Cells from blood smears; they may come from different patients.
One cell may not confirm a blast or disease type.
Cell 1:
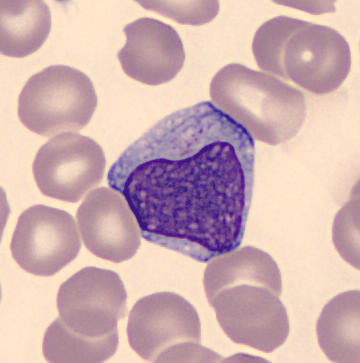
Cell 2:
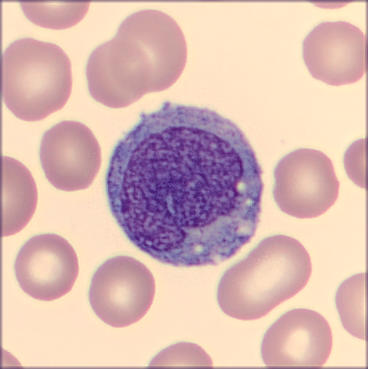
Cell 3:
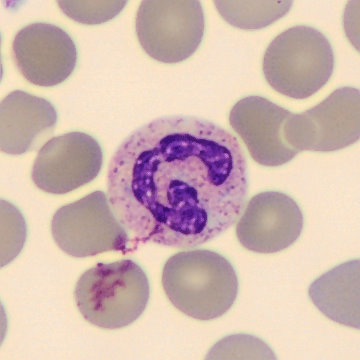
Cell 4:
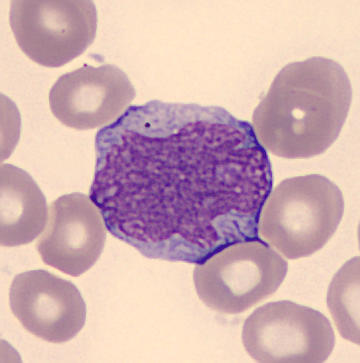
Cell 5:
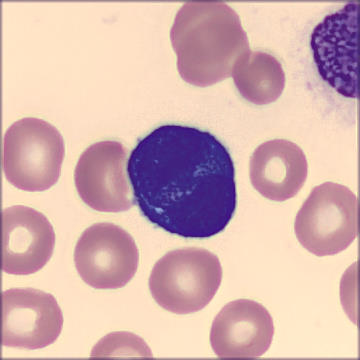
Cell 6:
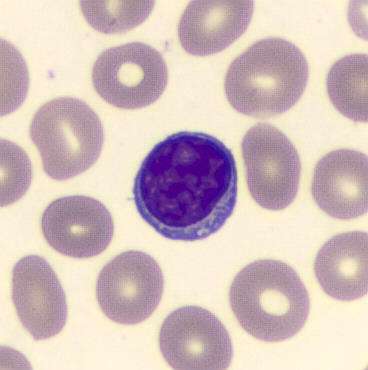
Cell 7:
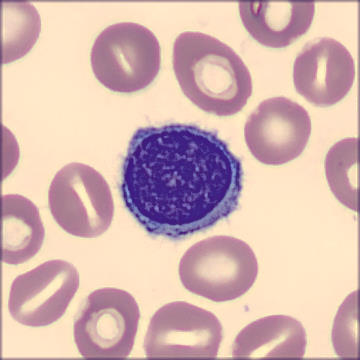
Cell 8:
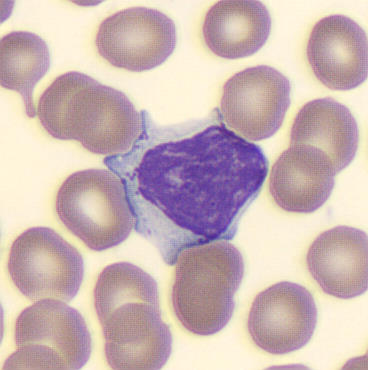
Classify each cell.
Cell 1: hyperbasophilic/activated lymphocyte
Cell 2: monocyte
Cell 3: neutrophil
Cell 4: mantle cell lymphoma cell
Cell 5: acute promyelocytic leukemia (AML-M3) cell
Cell 6: lymphocyte
Cell 7: mantle cell lymphoma cell
Cell 8: large granular lymphocyte